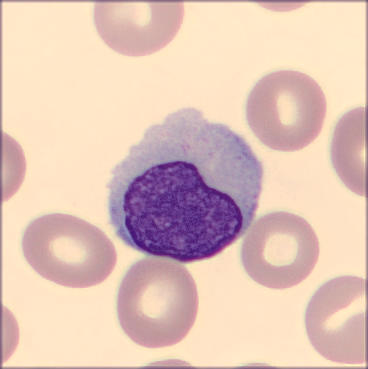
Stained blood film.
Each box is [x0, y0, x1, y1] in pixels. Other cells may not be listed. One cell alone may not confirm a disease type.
[106, 110, 263, 264]: marginal zone lymphoma cell